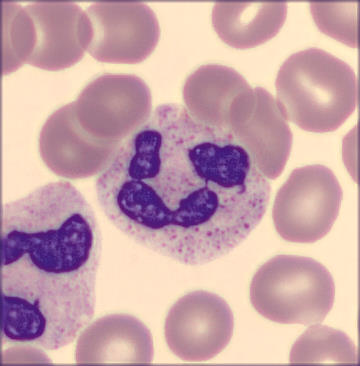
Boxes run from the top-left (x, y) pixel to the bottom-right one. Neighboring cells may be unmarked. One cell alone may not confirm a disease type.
Peripheral blood smear.
Neutrophil: (93, 103) to (269, 267)